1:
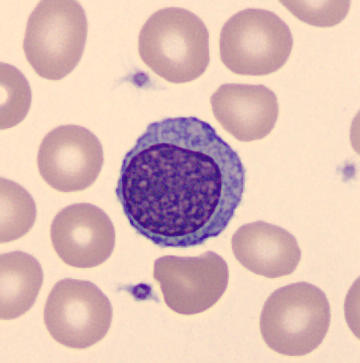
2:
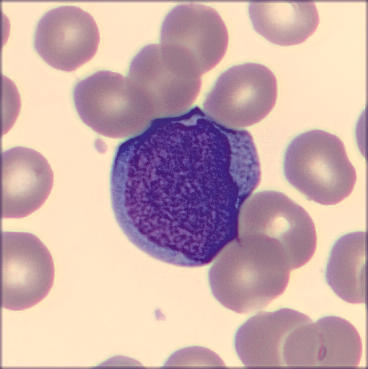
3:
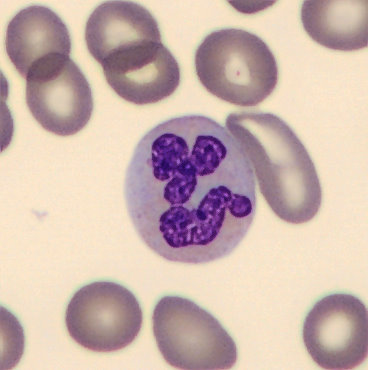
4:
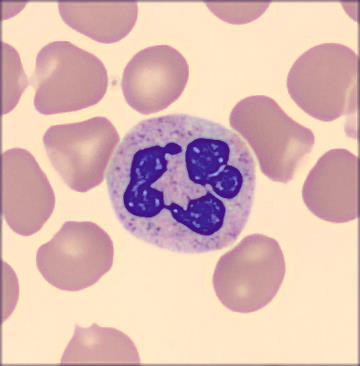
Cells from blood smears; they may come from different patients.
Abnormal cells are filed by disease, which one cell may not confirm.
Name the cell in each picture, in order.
1: hyperbasophilic/activated lymphocyte
2: myeloblast
3: neutrophil
4: neutrophil